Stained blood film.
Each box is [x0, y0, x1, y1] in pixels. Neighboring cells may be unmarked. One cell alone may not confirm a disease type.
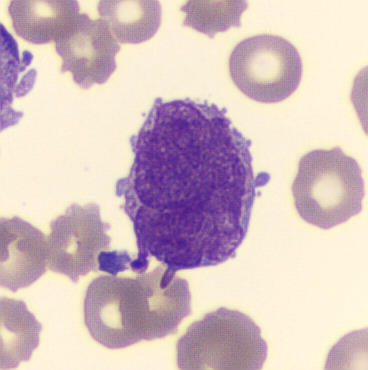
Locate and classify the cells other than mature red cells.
Acute promyelocytic leukemia (AML-M3) cell: [115, 95, 258, 271]